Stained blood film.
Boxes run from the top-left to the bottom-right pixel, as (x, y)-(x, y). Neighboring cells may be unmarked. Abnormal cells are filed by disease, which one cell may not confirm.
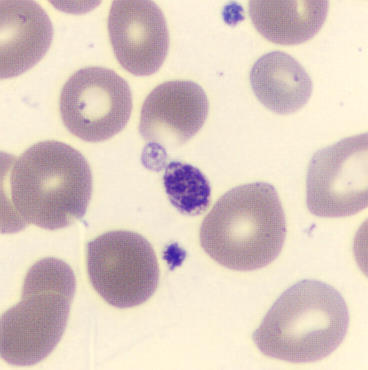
Giant platelet: (146, 152)-(211, 215)